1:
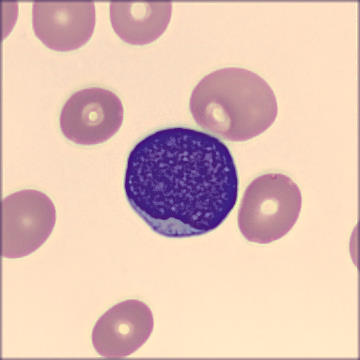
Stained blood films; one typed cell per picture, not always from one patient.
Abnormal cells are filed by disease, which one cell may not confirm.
Lymphoblast.
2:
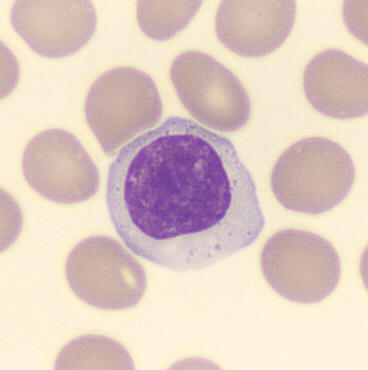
Large granular lymphocyte.
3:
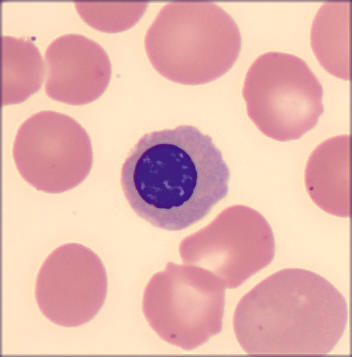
Erythroblast.
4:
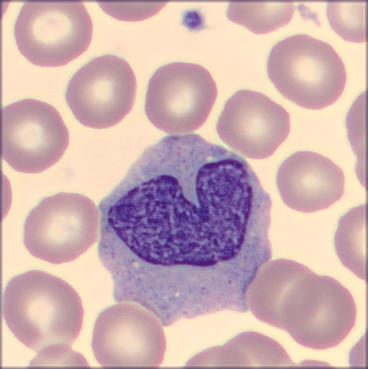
Monocyte.
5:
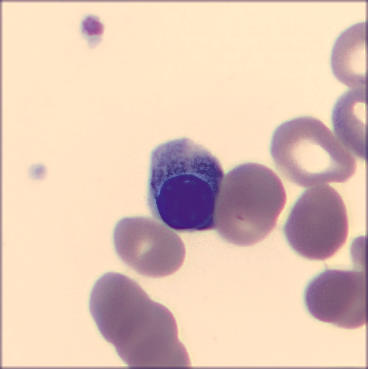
Erythroblast.
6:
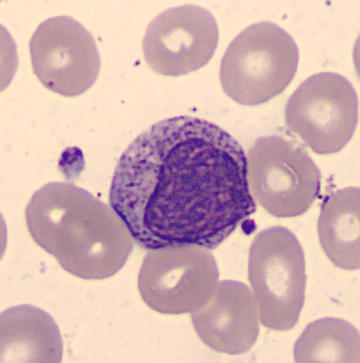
Myelocyte.
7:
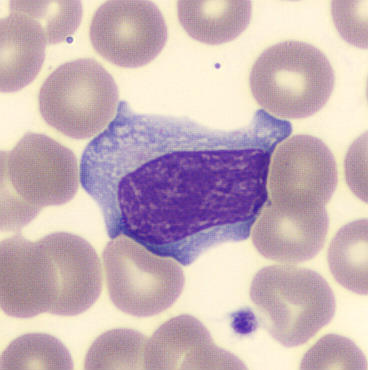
Hyperbasophilic/activated lymphocyte.
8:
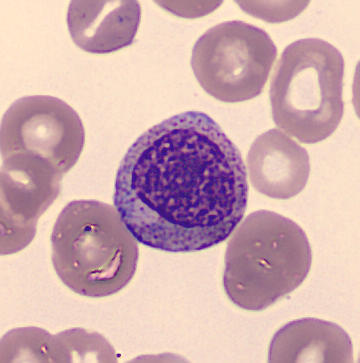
Myelocyte.